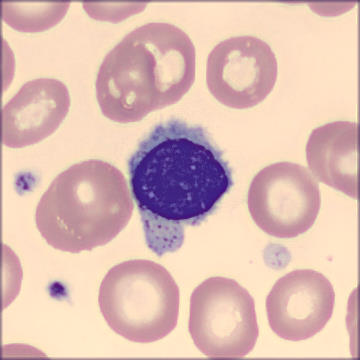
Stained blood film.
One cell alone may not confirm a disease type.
The cell is a large granular lymphocyte.